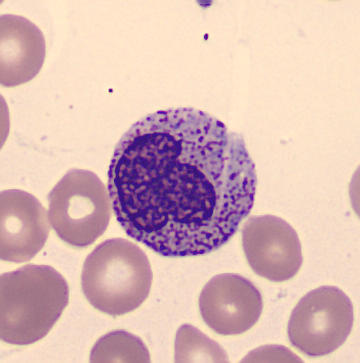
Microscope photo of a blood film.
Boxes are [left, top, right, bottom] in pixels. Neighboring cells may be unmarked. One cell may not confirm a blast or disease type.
Metamyelocyte: [105, 106, 258, 259]